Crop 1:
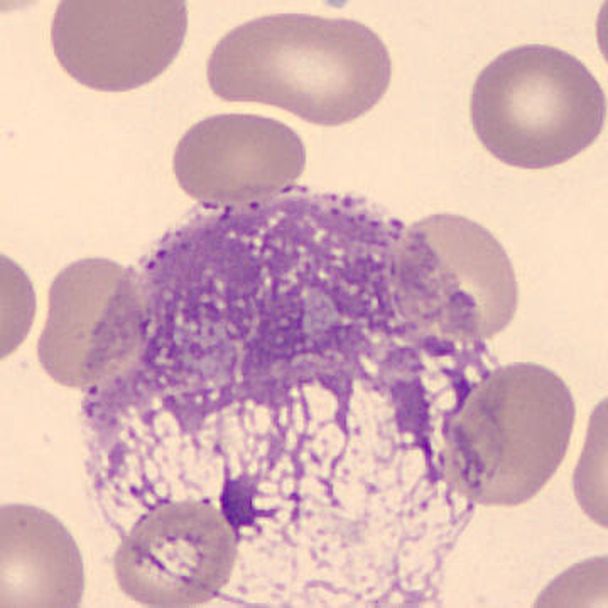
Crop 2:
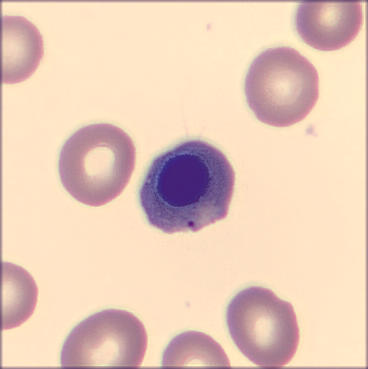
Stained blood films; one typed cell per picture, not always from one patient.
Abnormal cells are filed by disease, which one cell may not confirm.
Crop 1: lysed cell
Crop 2: erythroblast